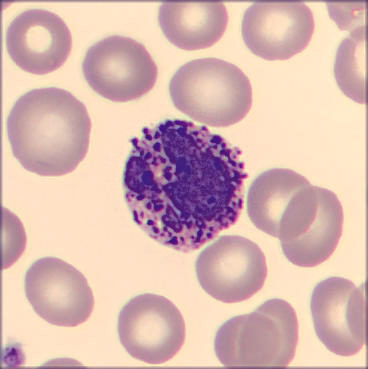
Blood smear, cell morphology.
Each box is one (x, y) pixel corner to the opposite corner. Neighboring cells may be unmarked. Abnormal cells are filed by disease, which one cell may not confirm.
Basophil: (119, 117) to (247, 254)